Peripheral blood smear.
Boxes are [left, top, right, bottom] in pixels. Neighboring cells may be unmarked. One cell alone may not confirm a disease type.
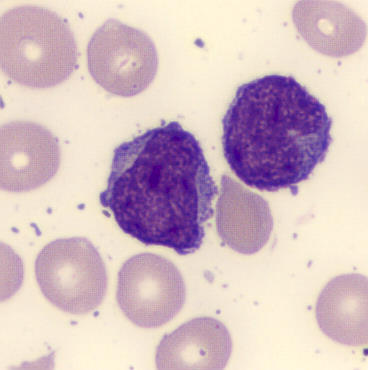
[98, 120, 219, 255]: lymphoblast
[220, 71, 334, 193]: lymphoblast